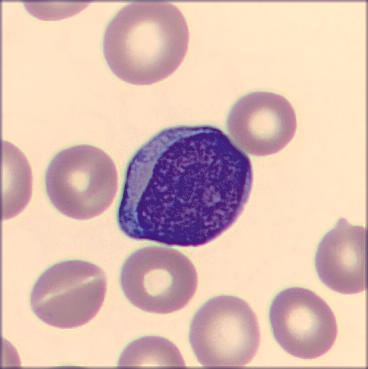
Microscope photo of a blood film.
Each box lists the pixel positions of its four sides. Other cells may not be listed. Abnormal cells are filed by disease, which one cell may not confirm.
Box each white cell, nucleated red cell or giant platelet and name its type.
Undifferentiated blast: left=116, top=122, right=254, bottom=249